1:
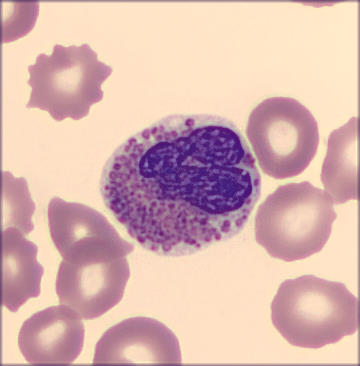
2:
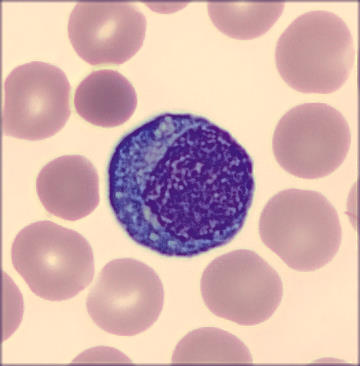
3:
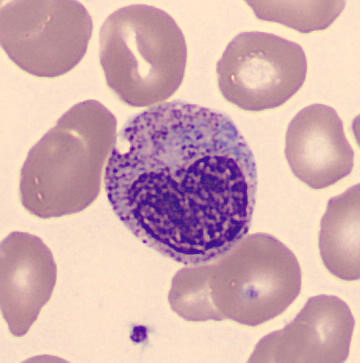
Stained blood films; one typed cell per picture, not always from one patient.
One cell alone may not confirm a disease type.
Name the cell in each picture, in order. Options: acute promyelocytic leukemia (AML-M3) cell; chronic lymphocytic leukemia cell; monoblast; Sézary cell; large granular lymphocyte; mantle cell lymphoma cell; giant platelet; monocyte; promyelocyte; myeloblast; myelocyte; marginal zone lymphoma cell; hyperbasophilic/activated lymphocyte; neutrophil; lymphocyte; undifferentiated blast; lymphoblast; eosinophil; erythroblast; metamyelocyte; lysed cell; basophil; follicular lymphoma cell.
1: eosinophil
2: hyperbasophilic/activated lymphocyte
3: metamyelocyte